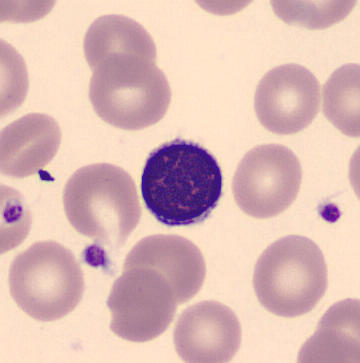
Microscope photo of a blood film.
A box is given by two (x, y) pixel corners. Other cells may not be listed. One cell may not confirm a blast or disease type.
(138, 137)-(224, 227): chronic lymphocytic leukemia cell